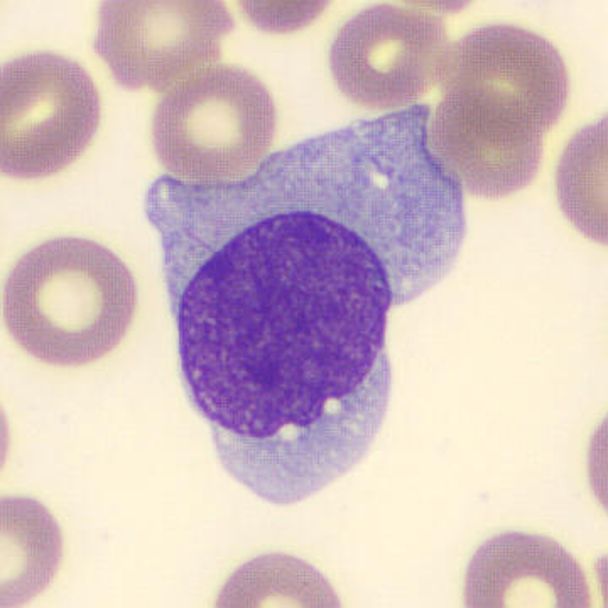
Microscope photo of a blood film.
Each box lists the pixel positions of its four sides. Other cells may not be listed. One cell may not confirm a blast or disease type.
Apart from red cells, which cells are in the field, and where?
Monoblast: left=146, top=107, right=465, bottom=508